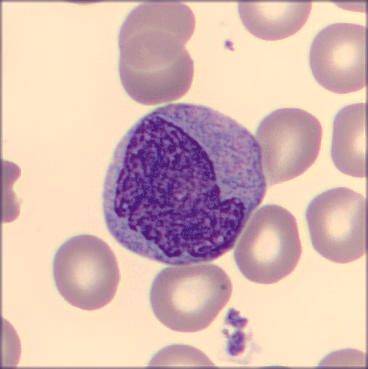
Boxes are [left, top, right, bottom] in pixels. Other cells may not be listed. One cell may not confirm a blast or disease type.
Stained blood film.
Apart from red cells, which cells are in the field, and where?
Monocyte: [99, 100, 264, 266]